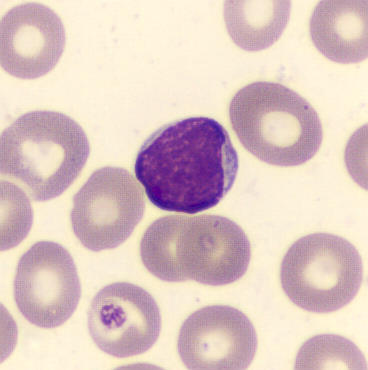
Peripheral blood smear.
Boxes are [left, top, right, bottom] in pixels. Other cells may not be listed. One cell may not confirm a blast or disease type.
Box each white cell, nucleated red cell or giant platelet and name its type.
Lymphocyte: [128, 108, 235, 208]